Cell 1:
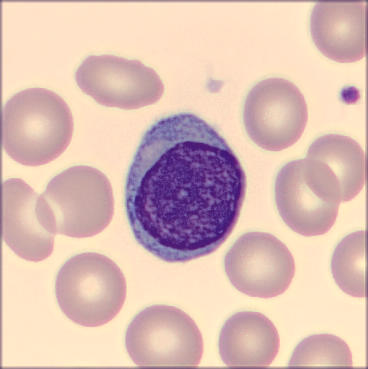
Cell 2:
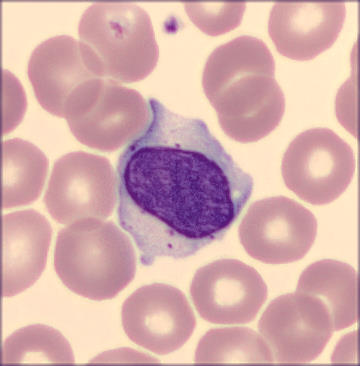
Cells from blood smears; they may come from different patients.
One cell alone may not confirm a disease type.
Cell 1: chronic lymphocytic leukemia cell
Cell 2: large granular lymphocyte